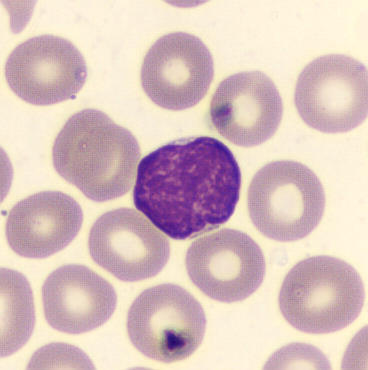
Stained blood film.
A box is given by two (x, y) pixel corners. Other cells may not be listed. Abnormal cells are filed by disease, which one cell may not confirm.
Mantle cell lymphoma cell: (132, 133)-(243, 240)